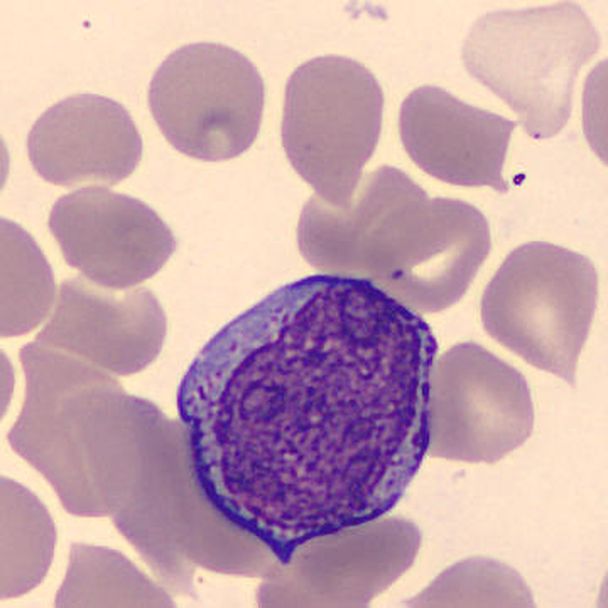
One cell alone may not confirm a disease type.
Peripheral blood smear.
Myeloblast.